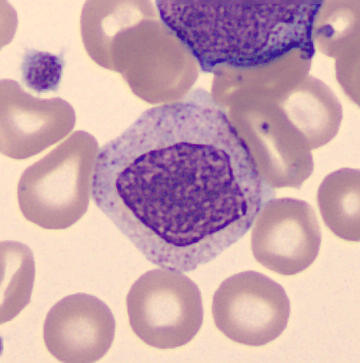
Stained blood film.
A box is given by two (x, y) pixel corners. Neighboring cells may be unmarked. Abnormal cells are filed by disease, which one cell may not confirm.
Myelocyte: (92, 96)-(263, 274)